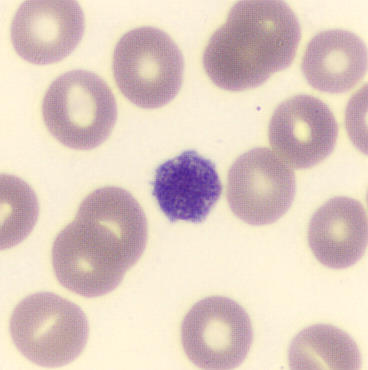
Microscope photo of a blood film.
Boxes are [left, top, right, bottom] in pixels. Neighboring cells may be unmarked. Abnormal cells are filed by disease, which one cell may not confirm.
Giant platelet: [150, 147, 225, 224]